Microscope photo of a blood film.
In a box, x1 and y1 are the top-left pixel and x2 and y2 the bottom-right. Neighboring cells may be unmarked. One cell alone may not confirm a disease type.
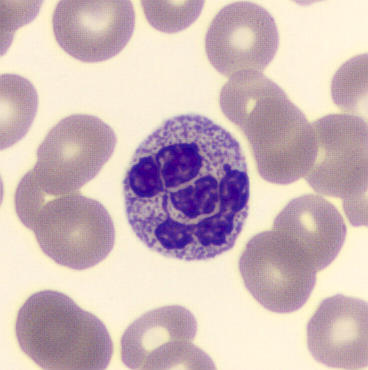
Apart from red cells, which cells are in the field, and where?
Neutrophil: x1=121 y1=111 x2=254 y2=265